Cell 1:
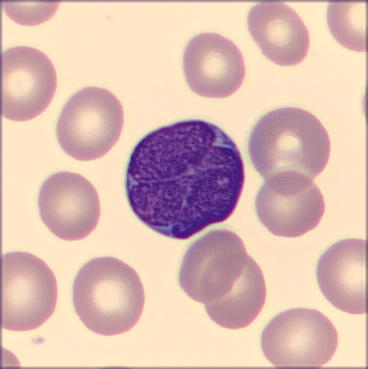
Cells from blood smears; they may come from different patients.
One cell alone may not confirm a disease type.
Lymphoblast.
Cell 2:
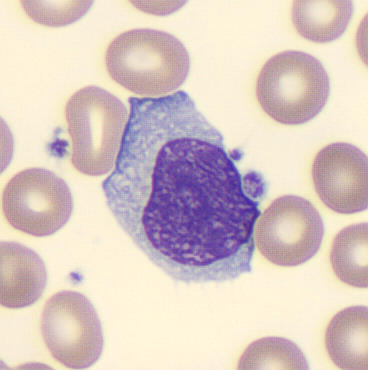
Hyperbasophilic/activated lymphocyte.
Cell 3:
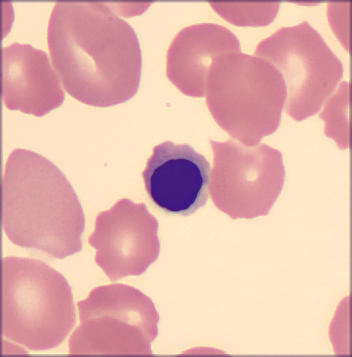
Erythroblast.
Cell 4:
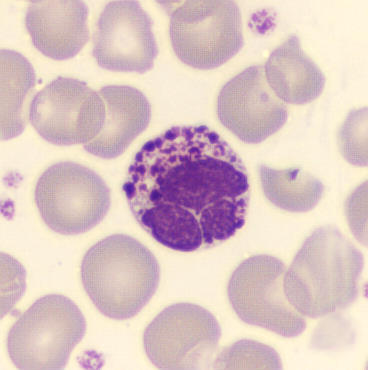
Basophil.